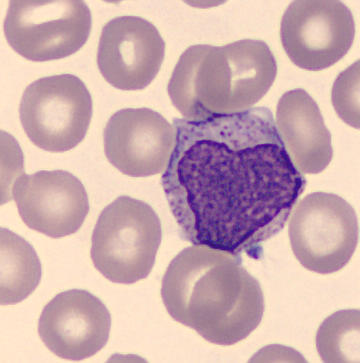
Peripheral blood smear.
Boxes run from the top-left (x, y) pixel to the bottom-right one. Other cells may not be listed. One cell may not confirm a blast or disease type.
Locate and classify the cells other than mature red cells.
Myelocyte: (159, 104) to (304, 258)